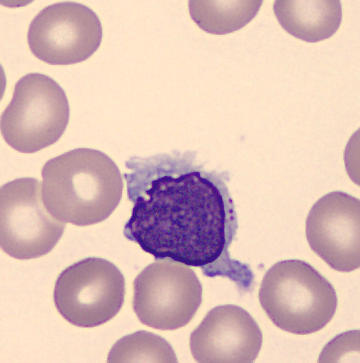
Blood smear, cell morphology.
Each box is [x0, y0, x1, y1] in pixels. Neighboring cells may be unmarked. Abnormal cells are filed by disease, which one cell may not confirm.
[123, 151, 237, 270]: large granular lymphocyte